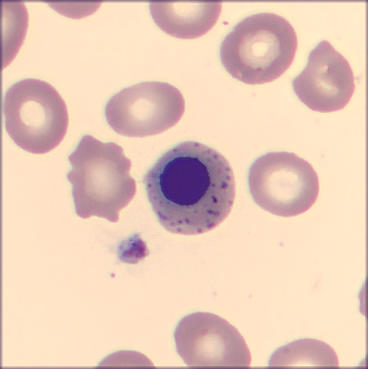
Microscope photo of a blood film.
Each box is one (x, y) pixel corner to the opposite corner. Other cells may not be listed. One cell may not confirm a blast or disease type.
(144, 138) to (235, 237): erythroblast